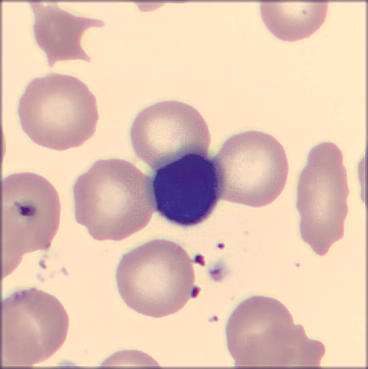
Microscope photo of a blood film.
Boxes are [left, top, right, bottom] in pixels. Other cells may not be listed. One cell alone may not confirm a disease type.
Erythroblast: [146, 150, 223, 228]